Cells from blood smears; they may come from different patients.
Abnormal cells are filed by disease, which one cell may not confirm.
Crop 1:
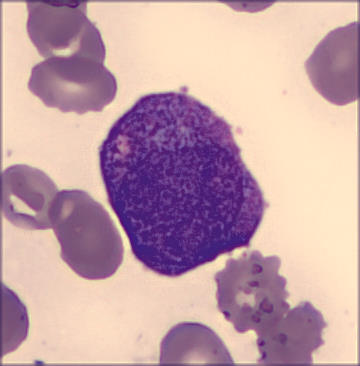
Acute promyelocytic leukemia (AML-M3) cell.
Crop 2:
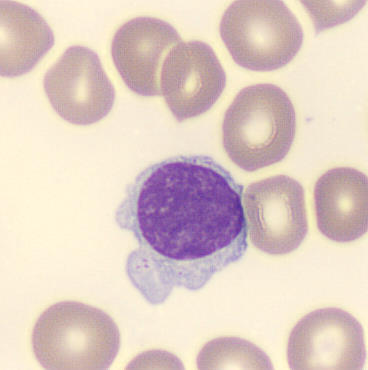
Large granular lymphocyte.
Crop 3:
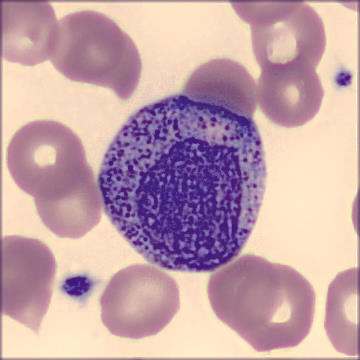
Promyelocyte.
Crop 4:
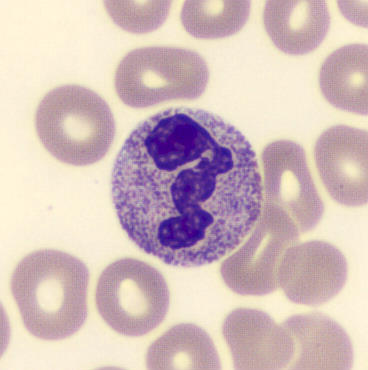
Neutrophil.
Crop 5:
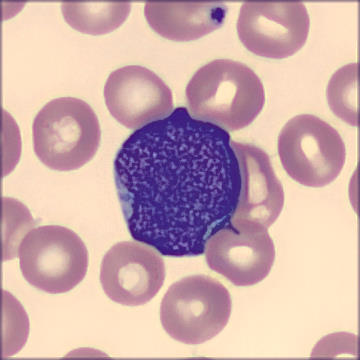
Undifferentiated blast.
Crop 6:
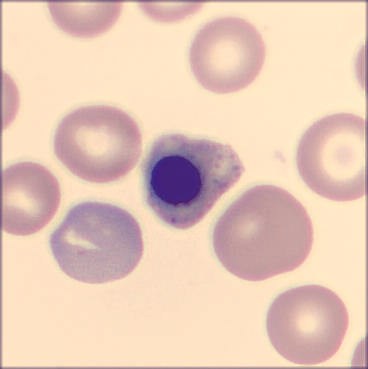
Erythroblast.